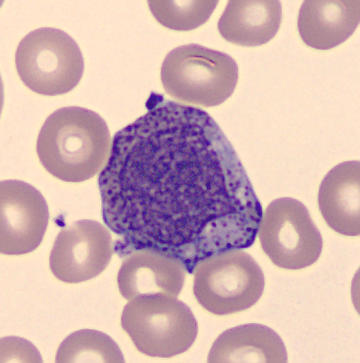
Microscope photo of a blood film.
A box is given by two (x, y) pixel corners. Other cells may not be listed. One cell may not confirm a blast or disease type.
Promyelocyte: (94, 92)-(262, 275)